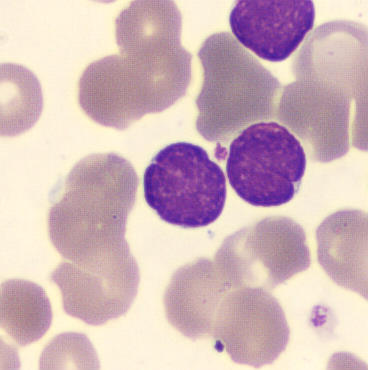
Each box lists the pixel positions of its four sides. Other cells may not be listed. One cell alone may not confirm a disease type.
Microscope photo of a blood film.
Follicular lymphoma cell: left=142, top=137, right=226, bottom=229
Follicular lymphoma cell: left=224, top=120, right=308, bottom=208